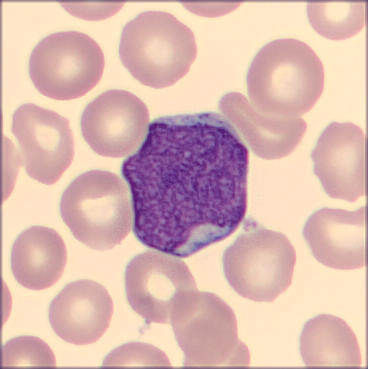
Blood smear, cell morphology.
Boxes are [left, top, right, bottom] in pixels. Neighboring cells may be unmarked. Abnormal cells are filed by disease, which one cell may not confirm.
[121, 108, 251, 258]: myeloblast